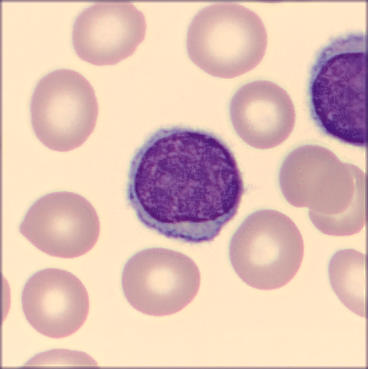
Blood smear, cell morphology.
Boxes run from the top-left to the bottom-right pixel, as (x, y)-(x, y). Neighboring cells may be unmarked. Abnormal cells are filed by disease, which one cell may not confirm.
Marginal zone lymphoma cell: (125, 124)-(244, 243)
Marginal zone lymphoma cell: (287, 17)-(368, 138)